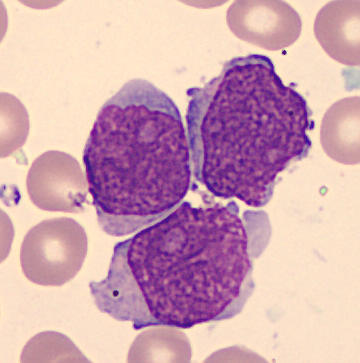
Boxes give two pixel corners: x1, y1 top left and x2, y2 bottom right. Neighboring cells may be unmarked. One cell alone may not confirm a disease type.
Microscope photo of a blood film.
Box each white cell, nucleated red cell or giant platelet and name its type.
Lymphoblast: x1=80 y1=79 x2=194 y2=237
Lymphoblast: x1=88 y1=200 x2=258 y2=329
Lymphoblast: x1=183 y1=53 x2=313 y2=208
3 cells are marked: lymphoblast (3).